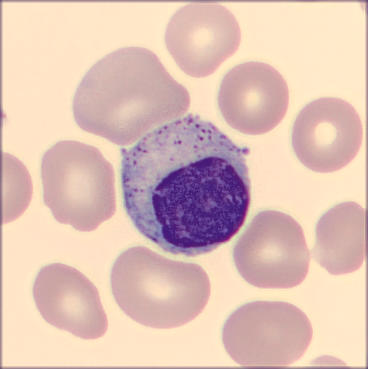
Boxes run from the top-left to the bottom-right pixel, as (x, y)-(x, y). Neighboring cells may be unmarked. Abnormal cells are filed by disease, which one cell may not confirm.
Blood smear, cell morphology.
(119, 115)-(253, 259): large granular lymphocyte